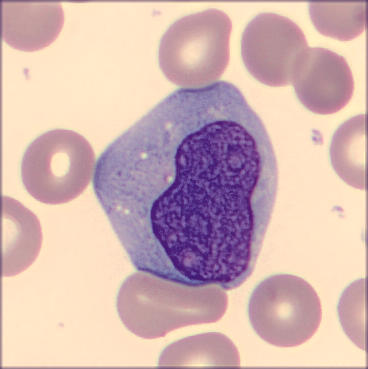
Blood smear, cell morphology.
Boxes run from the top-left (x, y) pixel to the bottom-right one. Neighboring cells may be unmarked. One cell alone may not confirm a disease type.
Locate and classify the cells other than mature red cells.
Hyperbasophilic/activated lymphocyte: (94, 81) to (277, 292)